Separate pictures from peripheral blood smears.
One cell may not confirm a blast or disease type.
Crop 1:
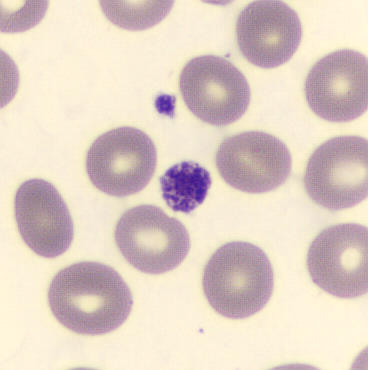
Giant platelet.
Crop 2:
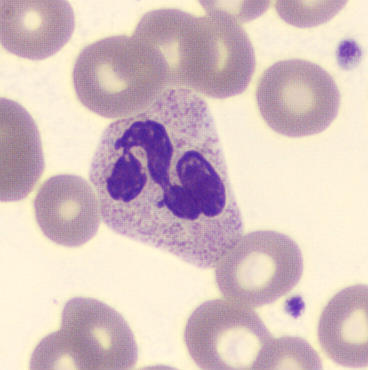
Neutrophil.